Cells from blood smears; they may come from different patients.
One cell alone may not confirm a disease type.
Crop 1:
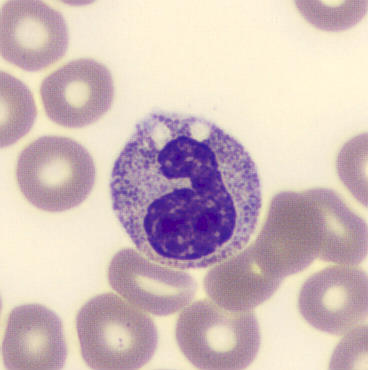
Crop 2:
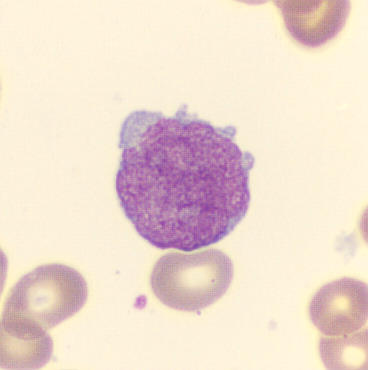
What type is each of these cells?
Crop 1: neutrophil
Crop 2: acute promyelocytic leukemia (AML-M3) cell